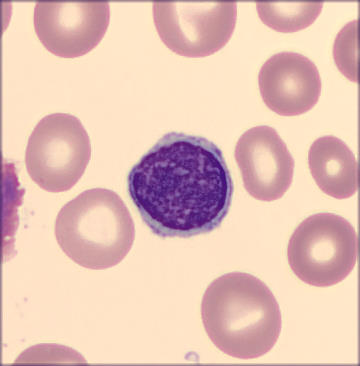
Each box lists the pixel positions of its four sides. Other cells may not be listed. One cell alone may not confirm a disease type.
Stained blood film.
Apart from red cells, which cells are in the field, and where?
Chronic lymphocytic leukemia cell: left=126, top=130, right=234, bottom=239